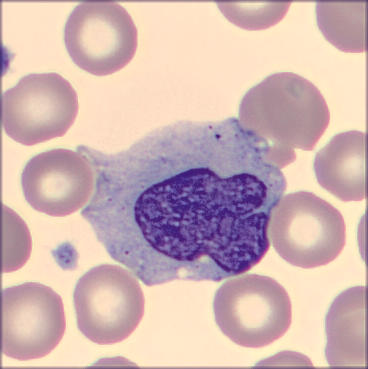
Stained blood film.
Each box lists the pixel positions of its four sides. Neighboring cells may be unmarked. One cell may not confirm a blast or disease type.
Monocyte: left=82, top=116, right=287, bottom=287